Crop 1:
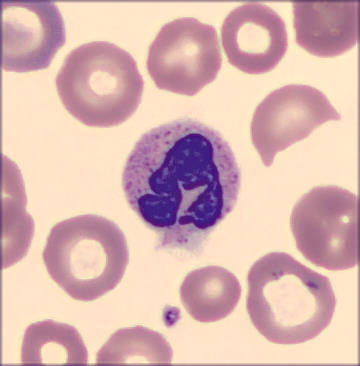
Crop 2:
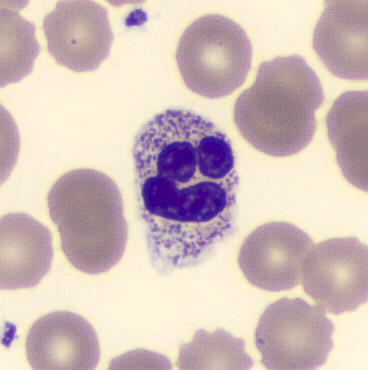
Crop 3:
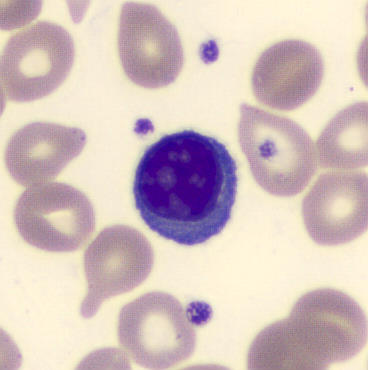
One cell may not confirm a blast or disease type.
Cells from blood smears; they may come from different patients.
Crop 1: neutrophil
Crop 2: neutrophil
Crop 3: lymphocyte